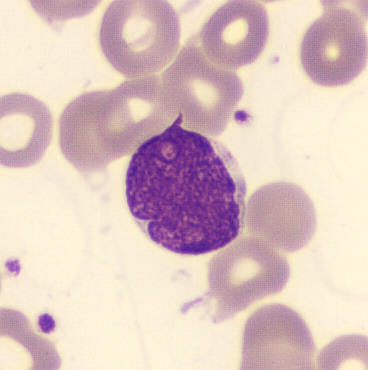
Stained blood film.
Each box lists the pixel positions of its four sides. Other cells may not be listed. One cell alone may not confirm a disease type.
left=124, top=123, right=247, bottom=258: myeloblast